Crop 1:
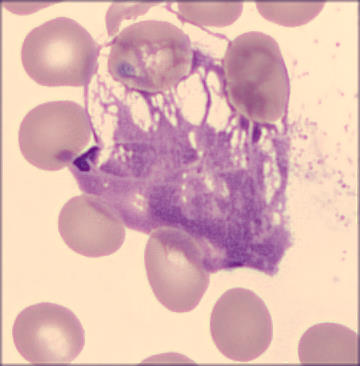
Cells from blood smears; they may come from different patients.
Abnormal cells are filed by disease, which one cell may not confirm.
Lysed cell.
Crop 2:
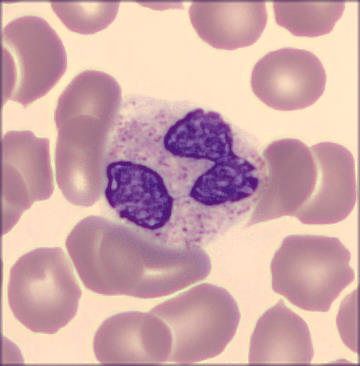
Neutrophil.